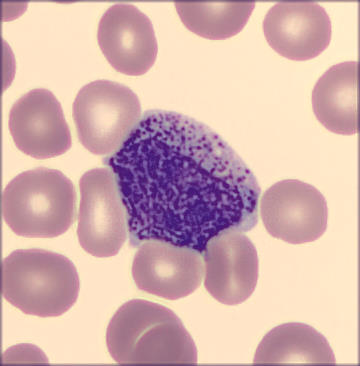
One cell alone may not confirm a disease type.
Peripheral blood smear.
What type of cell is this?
Myelocyte.